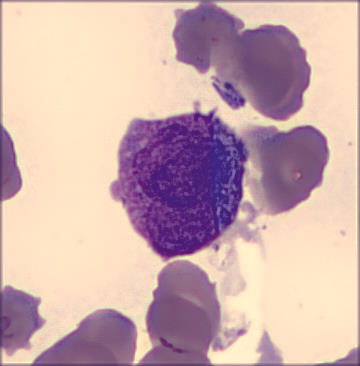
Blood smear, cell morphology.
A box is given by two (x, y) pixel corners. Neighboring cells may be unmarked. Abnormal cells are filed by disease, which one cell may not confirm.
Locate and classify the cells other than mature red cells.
Acute promyelocytic leukemia (AML-M3) cell: (108, 111)-(248, 261)